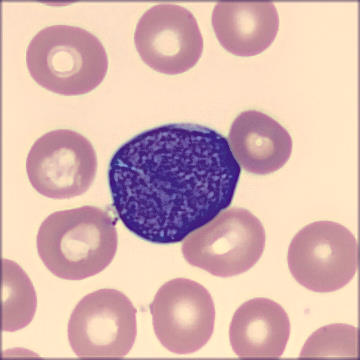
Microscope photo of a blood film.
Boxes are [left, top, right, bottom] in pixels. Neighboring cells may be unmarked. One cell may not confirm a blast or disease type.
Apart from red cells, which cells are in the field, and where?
Undifferentiated blast: [105, 119, 241, 246]